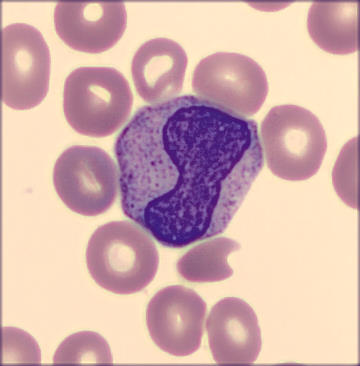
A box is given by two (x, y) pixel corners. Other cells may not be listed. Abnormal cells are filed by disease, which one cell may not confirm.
Microscope photo of a blood film.
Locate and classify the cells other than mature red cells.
Metamyelocyte: (113, 93)-(263, 248)